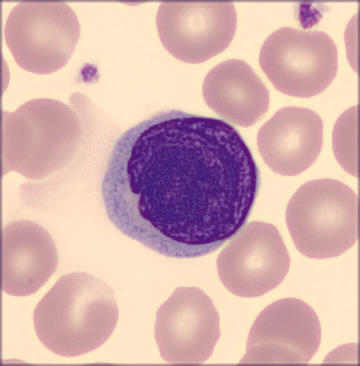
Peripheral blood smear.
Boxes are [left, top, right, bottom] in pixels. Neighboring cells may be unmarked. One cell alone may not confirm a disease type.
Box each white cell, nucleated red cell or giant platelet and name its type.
Sézary cell: [99, 107, 257, 260]